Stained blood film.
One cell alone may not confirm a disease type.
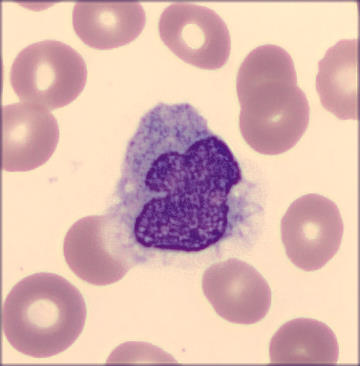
Monocyte.